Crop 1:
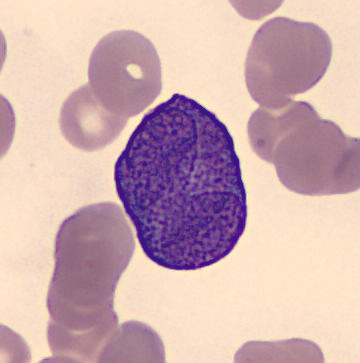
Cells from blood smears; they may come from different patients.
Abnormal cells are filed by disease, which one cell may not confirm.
Acute promyelocytic leukemia (AML-M3) cell.
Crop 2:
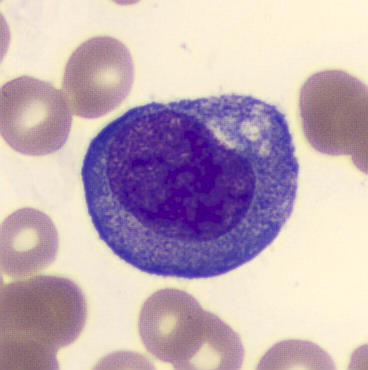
Monoblast.
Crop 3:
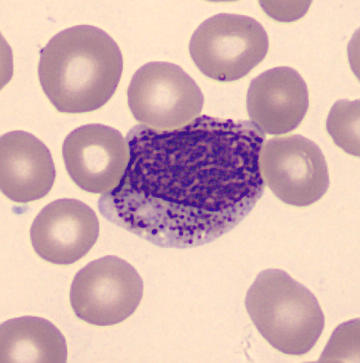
Myelocyte.